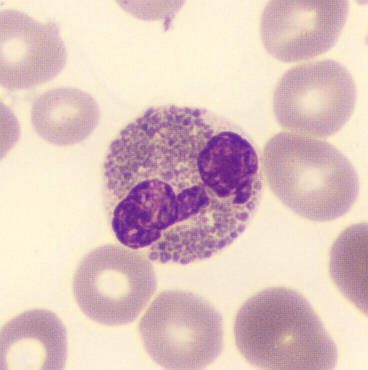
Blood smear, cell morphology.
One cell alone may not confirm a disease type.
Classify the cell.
Eosinophil.